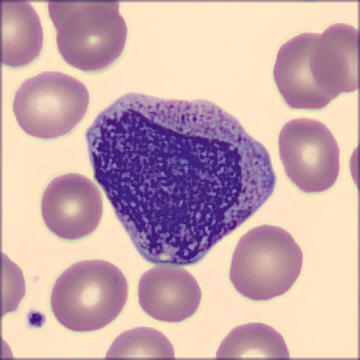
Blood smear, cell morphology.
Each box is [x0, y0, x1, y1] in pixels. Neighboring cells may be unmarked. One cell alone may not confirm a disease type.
Acute promyelocytic leukemia (AML-M3) cell: [84, 90, 278, 268]